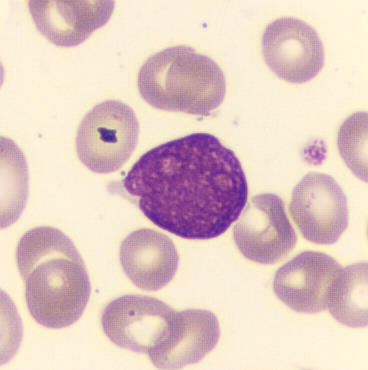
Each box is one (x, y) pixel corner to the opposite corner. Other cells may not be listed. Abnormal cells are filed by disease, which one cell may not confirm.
Stained blood film.
Lymphoblast: (121, 130) to (251, 241)